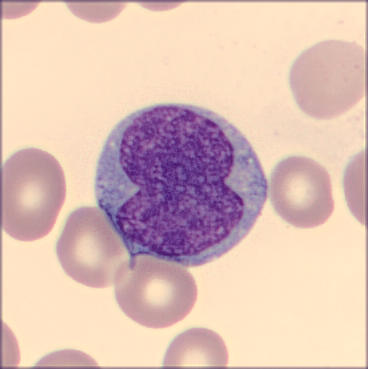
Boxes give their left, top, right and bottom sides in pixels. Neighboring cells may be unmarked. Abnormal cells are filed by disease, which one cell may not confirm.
Stained blood film.
left=94, top=100, right=266, bottom=270: monoblast